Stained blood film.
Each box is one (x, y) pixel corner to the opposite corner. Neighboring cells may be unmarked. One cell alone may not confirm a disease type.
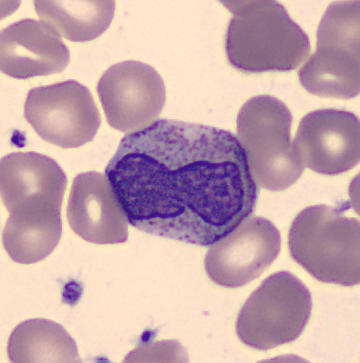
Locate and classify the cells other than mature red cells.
Metamyelocyte: (104, 114) to (258, 247)